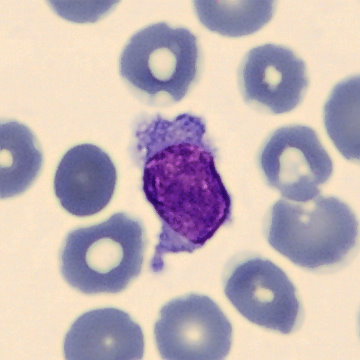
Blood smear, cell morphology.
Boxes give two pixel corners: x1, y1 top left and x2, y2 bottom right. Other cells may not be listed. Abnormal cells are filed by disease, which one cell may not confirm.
Chronic lymphocytic leukemia cell: x1=132 y1=110 x2=235 y2=255